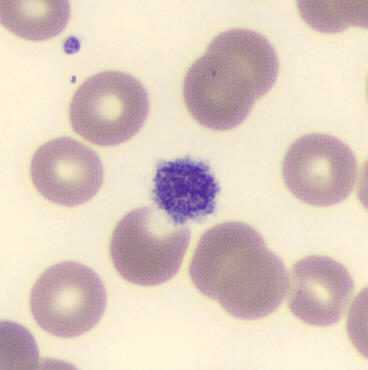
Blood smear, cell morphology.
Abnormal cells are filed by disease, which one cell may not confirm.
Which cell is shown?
This is a giant platelet.